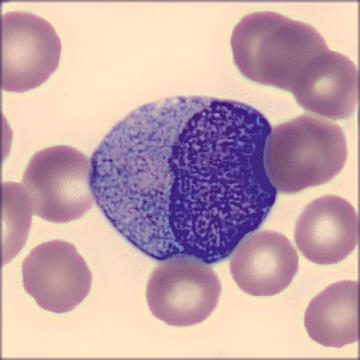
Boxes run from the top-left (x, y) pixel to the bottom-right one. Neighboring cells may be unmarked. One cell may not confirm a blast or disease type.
Stained blood film.
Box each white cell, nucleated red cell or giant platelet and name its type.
Acute promyelocytic leukemia (AML-M3) cell: (86, 90) to (280, 268)